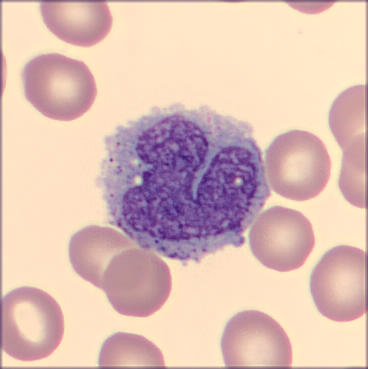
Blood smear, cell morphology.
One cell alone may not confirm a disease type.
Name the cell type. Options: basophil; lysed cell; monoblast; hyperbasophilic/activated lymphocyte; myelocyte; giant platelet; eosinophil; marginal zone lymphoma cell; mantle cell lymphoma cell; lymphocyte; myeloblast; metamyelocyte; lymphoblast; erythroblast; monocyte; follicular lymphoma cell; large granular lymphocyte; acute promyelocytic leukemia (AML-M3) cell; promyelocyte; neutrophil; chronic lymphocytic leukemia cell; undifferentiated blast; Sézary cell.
Monocyte.